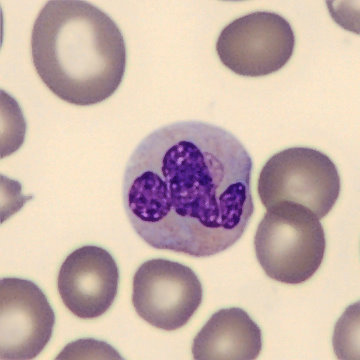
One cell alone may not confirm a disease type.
Microscope photo of a blood film.
Neutrophil.